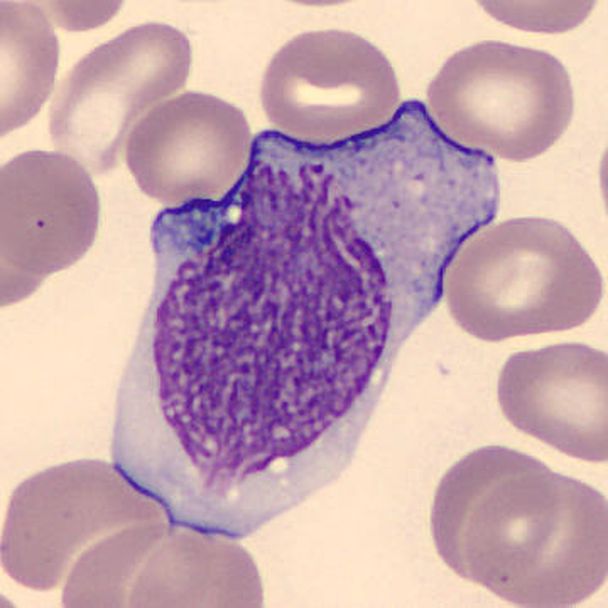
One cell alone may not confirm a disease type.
Peripheral blood smear.
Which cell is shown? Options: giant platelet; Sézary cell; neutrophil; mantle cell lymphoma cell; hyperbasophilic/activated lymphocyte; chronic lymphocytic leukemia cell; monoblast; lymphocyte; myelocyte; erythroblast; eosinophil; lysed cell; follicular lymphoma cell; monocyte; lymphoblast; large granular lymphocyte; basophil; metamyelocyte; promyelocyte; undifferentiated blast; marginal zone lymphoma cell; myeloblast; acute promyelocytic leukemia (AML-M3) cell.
The cell is a myeloblast.